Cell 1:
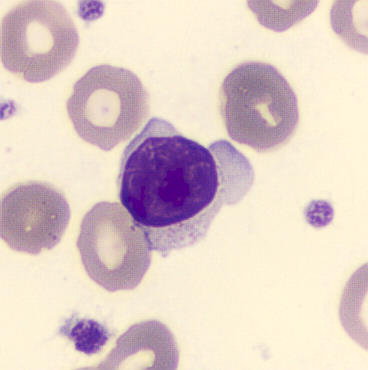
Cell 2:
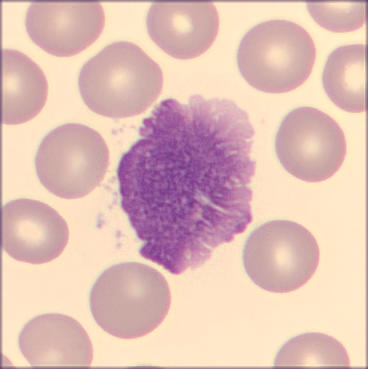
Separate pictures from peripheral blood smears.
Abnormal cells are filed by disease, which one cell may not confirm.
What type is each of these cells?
Cell 1: lymphocyte
Cell 2: lysed cell